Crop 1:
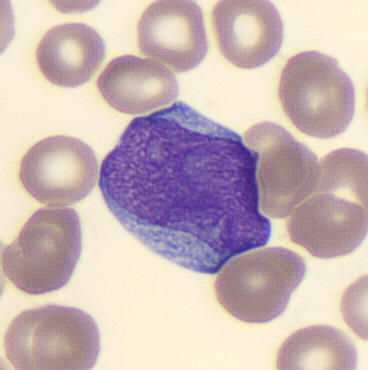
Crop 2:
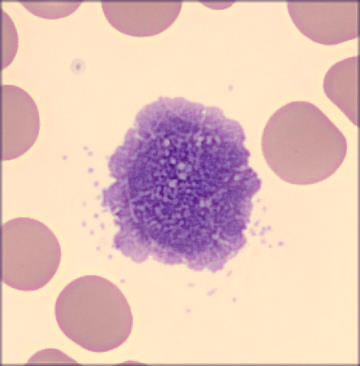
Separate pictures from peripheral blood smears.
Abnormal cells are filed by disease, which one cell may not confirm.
Crop 1: undifferentiated blast
Crop 2: lysed cell